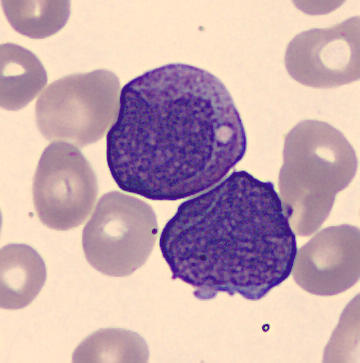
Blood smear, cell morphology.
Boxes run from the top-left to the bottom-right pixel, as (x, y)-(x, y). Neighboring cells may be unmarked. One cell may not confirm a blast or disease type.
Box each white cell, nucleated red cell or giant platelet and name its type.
Acute promyelocytic leukemia (AML-M3) cell: (102, 62)-(246, 202)
Acute promyelocytic leukemia (AML-M3) cell: (158, 170)-(295, 301)